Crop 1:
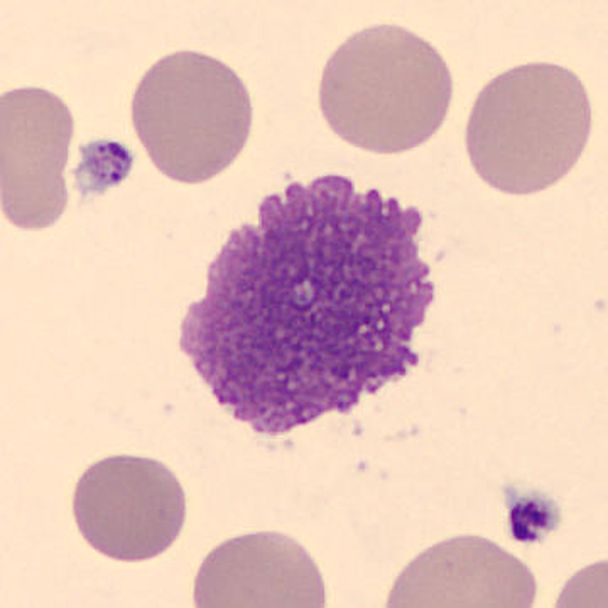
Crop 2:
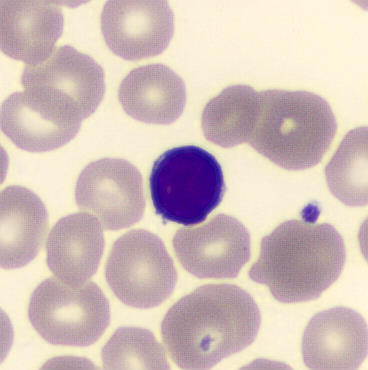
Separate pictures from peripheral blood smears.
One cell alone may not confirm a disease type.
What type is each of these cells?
Crop 1: lysed cell
Crop 2: chronic lymphocytic leukemia cell